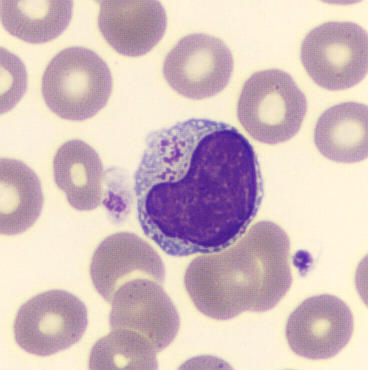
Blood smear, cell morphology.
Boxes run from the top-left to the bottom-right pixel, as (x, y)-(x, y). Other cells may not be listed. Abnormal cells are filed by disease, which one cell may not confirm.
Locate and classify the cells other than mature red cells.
Large granular lymphocyte: (132, 115)-(266, 259)